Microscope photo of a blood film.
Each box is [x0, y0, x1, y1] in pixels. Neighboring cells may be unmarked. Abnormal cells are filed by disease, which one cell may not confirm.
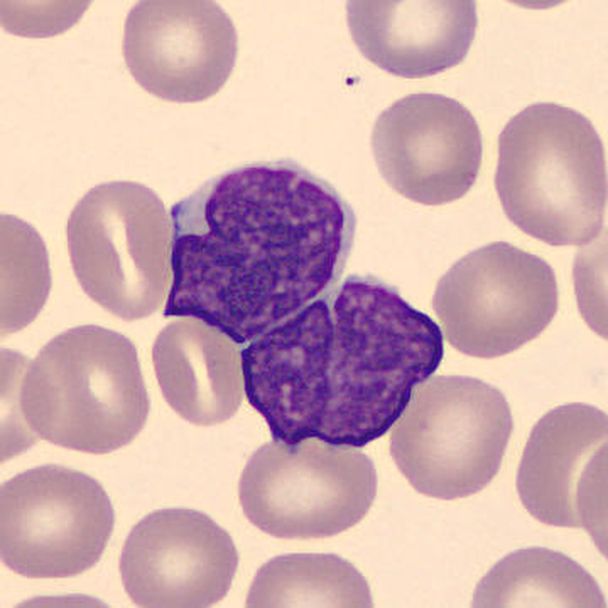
[160, 162, 324, 298]: follicular lymphoma cell
[217, 305, 408, 495]: follicular lymphoma cell